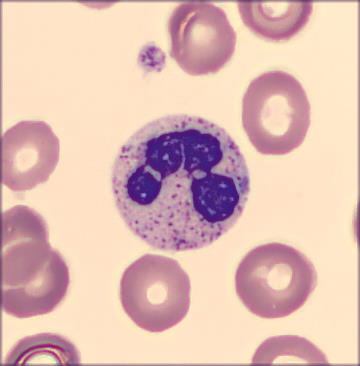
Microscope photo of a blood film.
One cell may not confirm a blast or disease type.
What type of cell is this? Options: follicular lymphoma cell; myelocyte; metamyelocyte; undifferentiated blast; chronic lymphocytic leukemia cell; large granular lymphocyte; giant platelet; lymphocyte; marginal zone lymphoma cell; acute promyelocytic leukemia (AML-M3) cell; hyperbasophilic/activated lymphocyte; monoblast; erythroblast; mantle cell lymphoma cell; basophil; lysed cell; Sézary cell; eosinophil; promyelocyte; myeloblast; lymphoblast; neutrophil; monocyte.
Neutrophil.